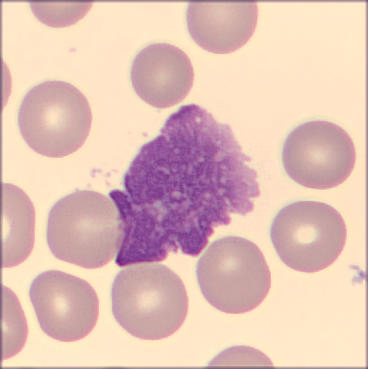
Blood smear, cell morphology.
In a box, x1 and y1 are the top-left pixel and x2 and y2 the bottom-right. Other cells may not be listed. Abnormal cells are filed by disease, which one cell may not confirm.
Lysed cell: x1=107 y1=102 x2=257 y2=264